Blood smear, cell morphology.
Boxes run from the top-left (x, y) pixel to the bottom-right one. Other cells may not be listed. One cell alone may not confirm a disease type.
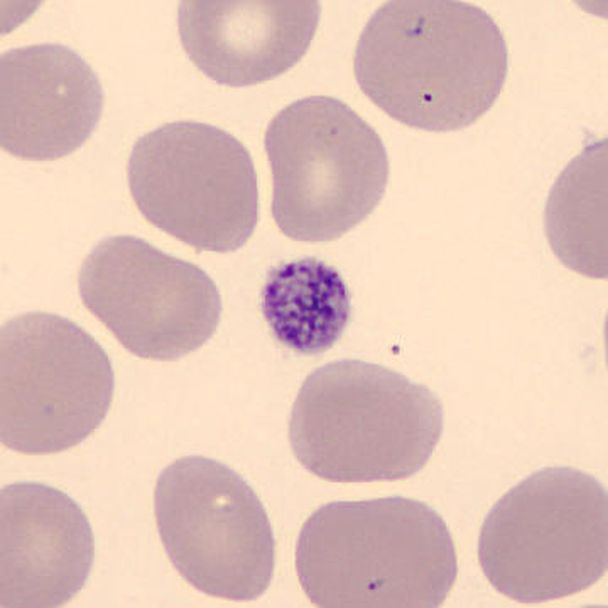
Giant platelet: (244, 261) to (368, 341)